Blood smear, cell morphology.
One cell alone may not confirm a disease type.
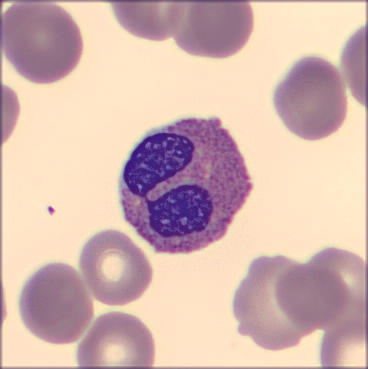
Cell type: eosinophil.